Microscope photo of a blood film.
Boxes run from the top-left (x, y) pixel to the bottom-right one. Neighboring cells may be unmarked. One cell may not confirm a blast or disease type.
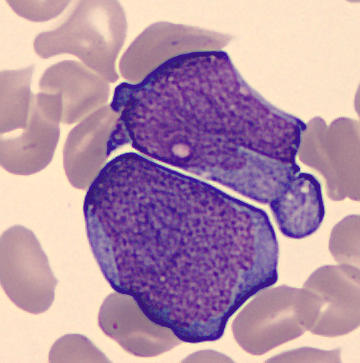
Myeloblast: (85, 169) to (309, 363)
Myeloblast: (107, 39) to (306, 171)